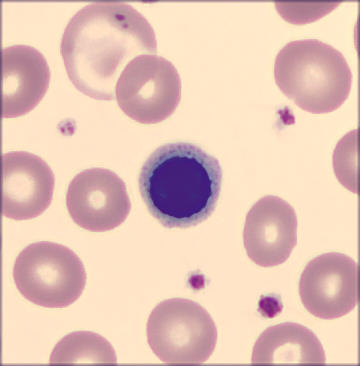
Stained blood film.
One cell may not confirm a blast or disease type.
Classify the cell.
This is an erythroblast.